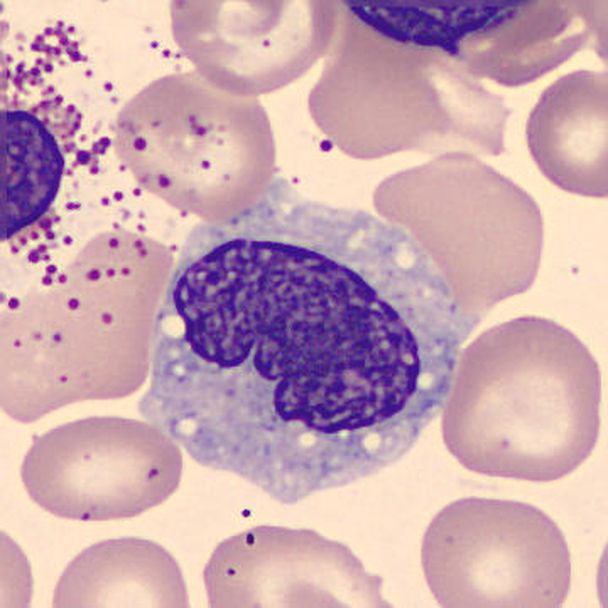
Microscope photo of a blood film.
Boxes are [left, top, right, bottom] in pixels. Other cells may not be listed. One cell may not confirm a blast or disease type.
[138, 189, 465, 505]: monocyte